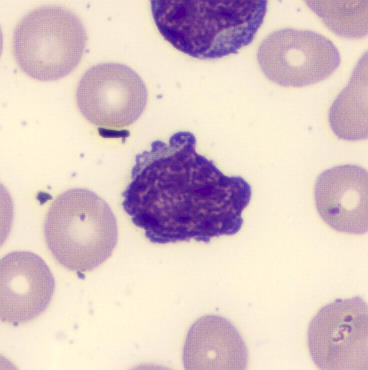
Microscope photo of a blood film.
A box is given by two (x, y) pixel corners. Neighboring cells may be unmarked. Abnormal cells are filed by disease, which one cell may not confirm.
Lymphoblast: (122, 129)-(253, 248)